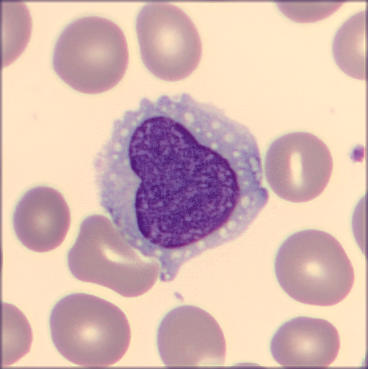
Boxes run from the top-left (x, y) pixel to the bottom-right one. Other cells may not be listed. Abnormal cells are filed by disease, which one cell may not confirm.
Blood smear, cell morphology.
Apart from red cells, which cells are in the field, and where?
Monocyte: (94, 89) to (267, 281)